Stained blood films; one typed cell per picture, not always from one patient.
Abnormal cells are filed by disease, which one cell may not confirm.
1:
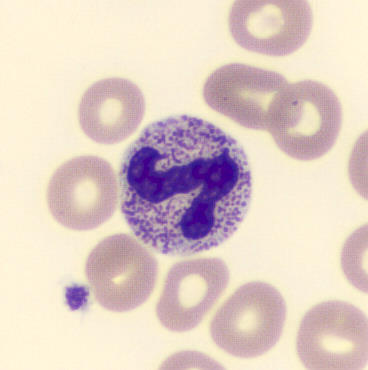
Neutrophil.
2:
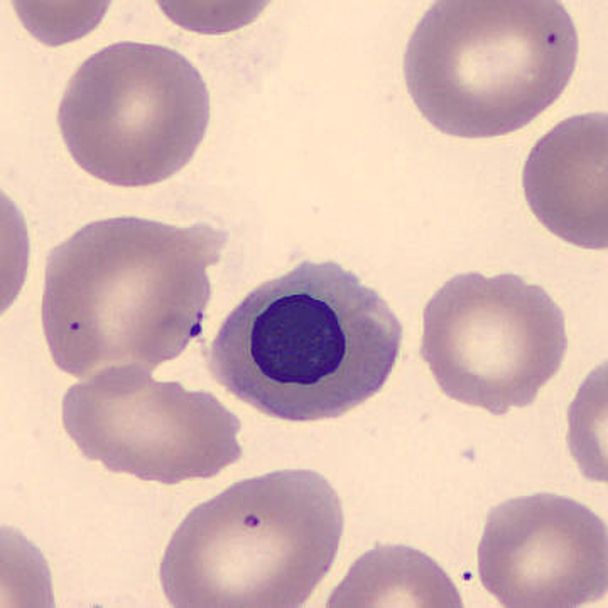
Erythroblast.
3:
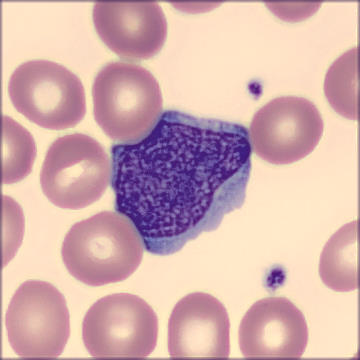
Undifferentiated blast.